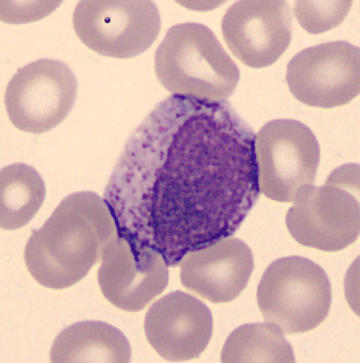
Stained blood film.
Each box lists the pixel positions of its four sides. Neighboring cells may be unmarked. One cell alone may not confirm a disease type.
left=104, top=90, right=261, bottom=268: myelocyte